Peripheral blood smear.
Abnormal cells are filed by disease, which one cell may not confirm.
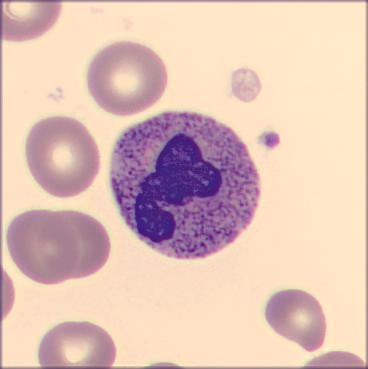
Neutrophil.